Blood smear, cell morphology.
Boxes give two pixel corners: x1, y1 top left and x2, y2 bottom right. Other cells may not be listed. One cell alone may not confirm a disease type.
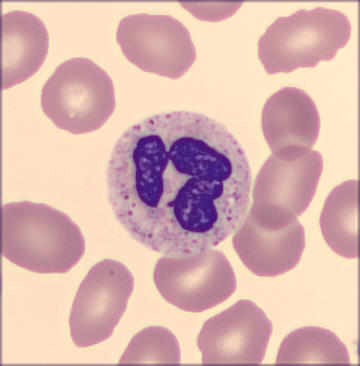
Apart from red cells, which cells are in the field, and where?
Neutrophil: x1=105 y1=108 x2=251 y2=256